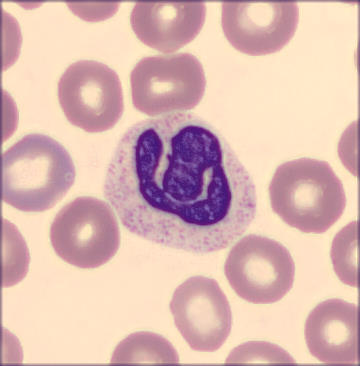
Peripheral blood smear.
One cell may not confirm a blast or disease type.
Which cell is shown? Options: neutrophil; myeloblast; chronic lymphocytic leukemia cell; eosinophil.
The cell is a neutrophil.